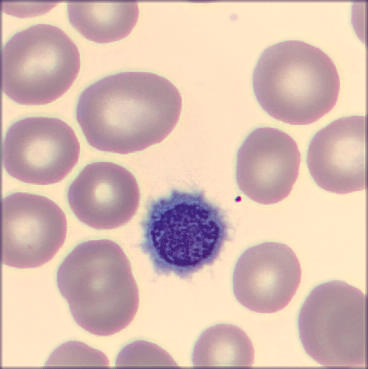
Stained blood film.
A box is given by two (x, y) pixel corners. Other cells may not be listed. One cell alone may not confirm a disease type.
Giant platelet: (140, 187)-(228, 278)